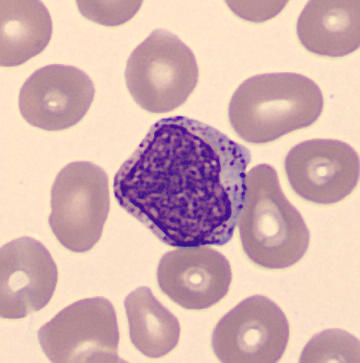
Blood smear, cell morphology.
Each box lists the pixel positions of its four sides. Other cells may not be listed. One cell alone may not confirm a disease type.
Myelocyte: left=111, top=114, right=250, bottom=250